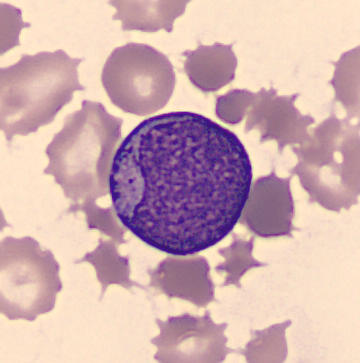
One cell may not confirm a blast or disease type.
Blood smear, cell morphology.
Large granular lymphocyte.